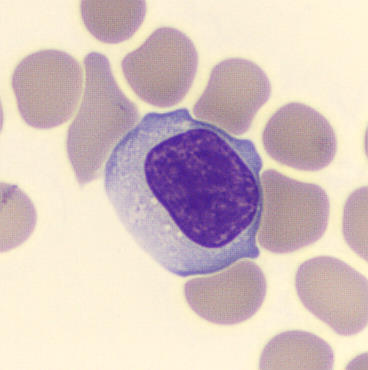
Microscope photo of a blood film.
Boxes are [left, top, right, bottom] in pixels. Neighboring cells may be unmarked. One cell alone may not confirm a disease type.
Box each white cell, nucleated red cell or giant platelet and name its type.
Hyperbasophilic/activated lymphocyte: [102, 105, 268, 278]